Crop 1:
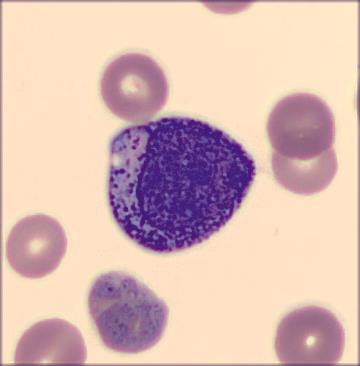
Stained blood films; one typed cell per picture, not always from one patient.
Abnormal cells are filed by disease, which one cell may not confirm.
Myelocyte.
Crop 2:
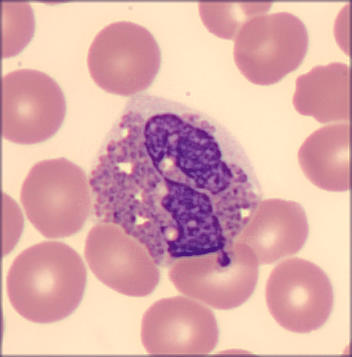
Eosinophil.
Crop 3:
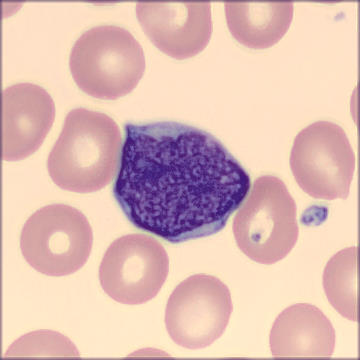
Undifferentiated blast.
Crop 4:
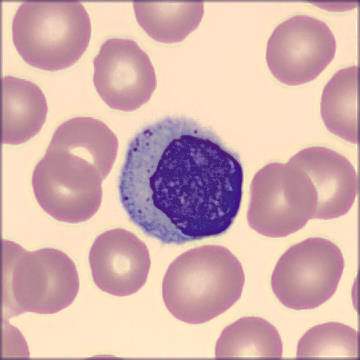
Large granular lymphocyte.